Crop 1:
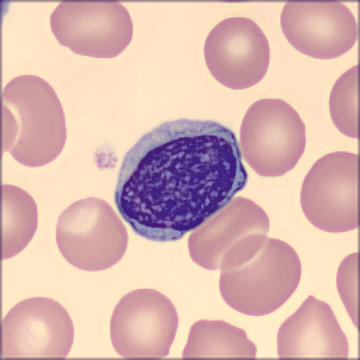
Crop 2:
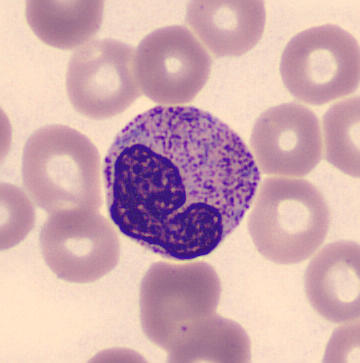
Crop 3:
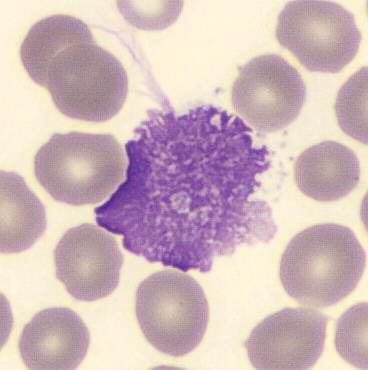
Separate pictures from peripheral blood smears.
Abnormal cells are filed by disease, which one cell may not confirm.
Crop 1: chronic lymphocytic leukemia cell
Crop 2: neutrophil
Crop 3: lysed cell